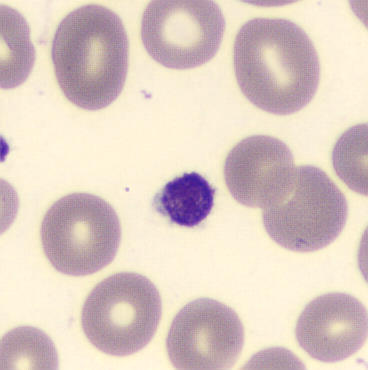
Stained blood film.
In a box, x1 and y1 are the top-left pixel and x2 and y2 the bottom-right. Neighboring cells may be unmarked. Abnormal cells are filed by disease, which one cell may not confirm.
x1=149 y1=154 x2=219 y2=233: giant platelet